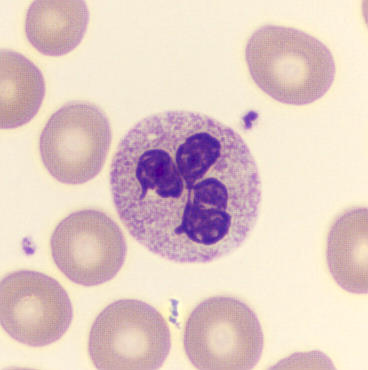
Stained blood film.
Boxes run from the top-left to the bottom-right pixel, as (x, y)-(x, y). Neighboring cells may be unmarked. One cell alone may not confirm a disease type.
(108, 108)-(263, 265): neutrophil